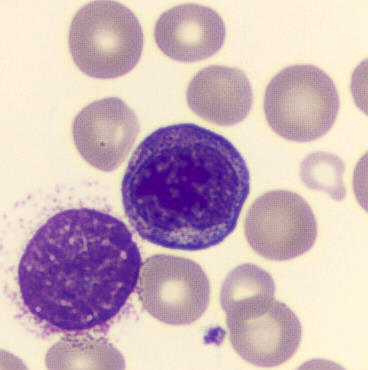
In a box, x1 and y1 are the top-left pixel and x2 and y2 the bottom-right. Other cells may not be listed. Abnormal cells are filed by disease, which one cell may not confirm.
Blood smear, cell morphology.
Lysed cell: x1=0 y1=180 x2=136 y2=345
Myelocyte: x1=121 y1=120 x2=254 y2=254